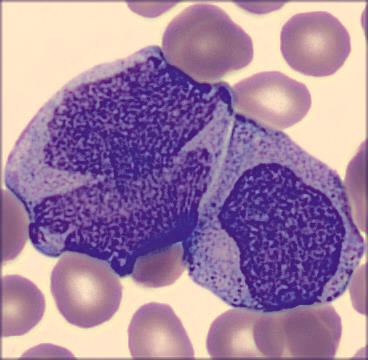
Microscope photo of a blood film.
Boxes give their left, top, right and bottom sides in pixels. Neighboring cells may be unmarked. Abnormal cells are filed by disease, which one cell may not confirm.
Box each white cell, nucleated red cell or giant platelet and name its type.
Acute promyelocytic leukemia (AML-M3) cell: left=9, top=44, right=246, bottom=286
Acute promyelocytic leukemia (AML-M3) cell: left=182, top=110, right=362, bottom=314